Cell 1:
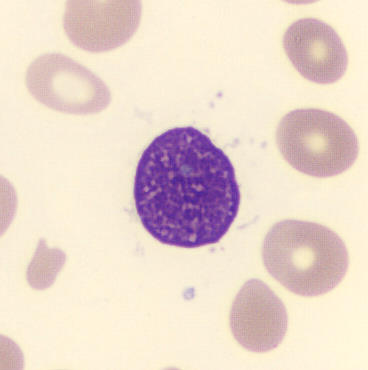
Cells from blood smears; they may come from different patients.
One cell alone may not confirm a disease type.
Lysed cell.
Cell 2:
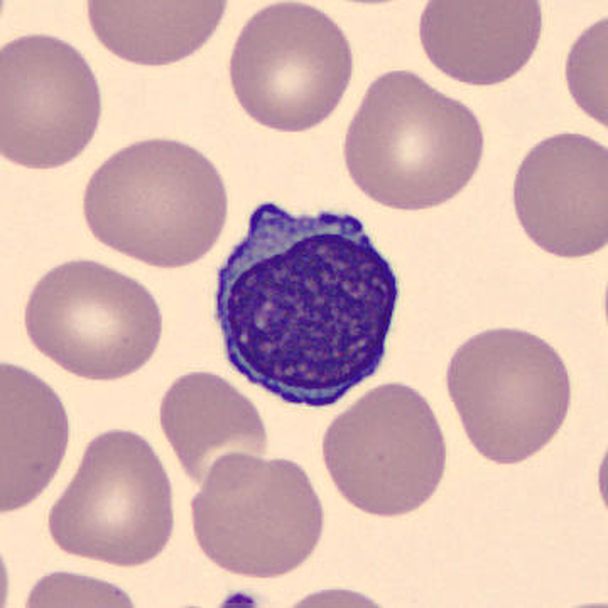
Chronic lymphocytic leukemia cell.
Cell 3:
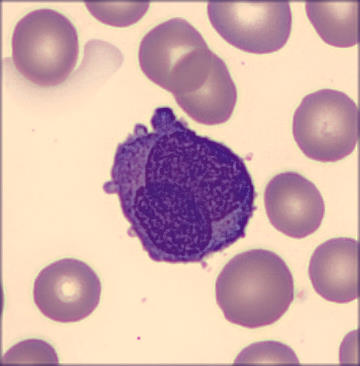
Acute promyelocytic leukemia (AML-M3) cell.
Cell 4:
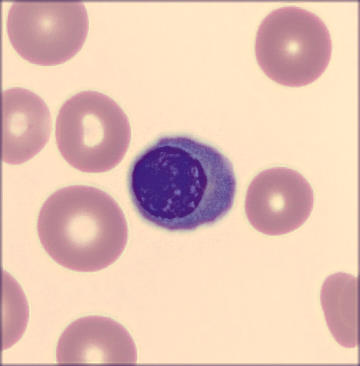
Erythroblast.